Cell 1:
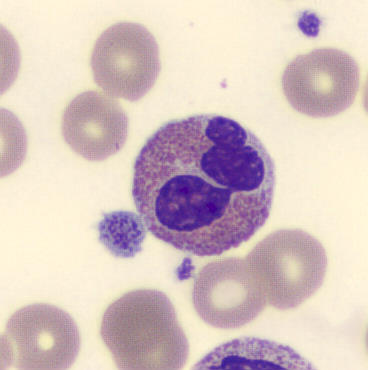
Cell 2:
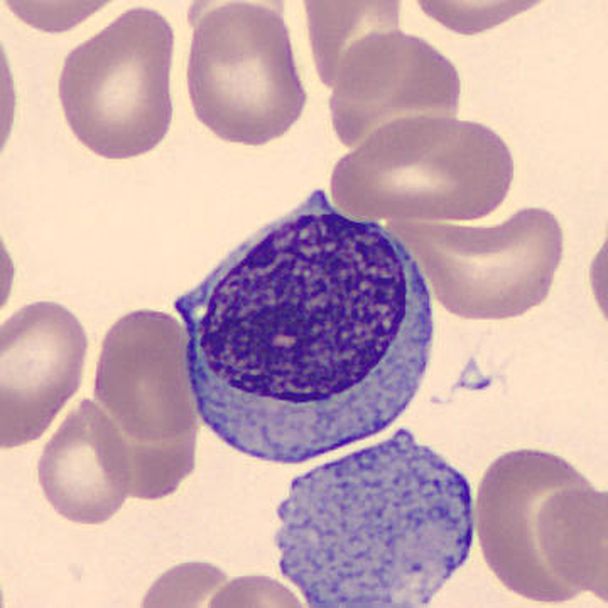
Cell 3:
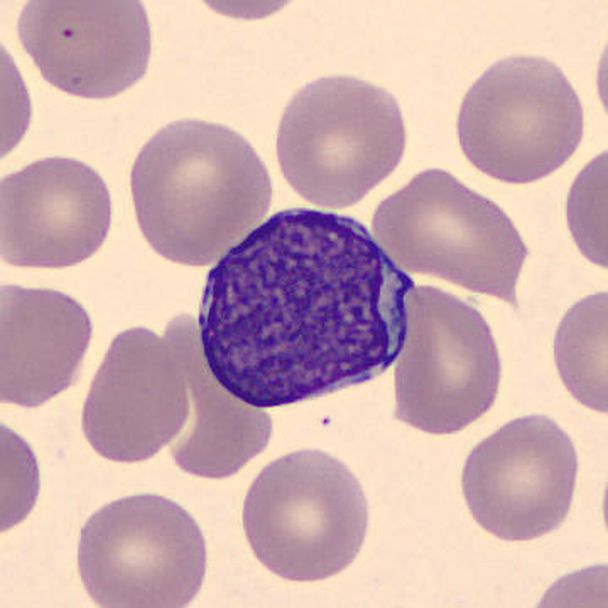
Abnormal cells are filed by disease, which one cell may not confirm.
Separate pictures from peripheral blood smears.
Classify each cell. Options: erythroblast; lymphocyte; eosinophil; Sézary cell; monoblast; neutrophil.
Cell 1: eosinophil
Cell 2: monoblast
Cell 3: lymphocyte